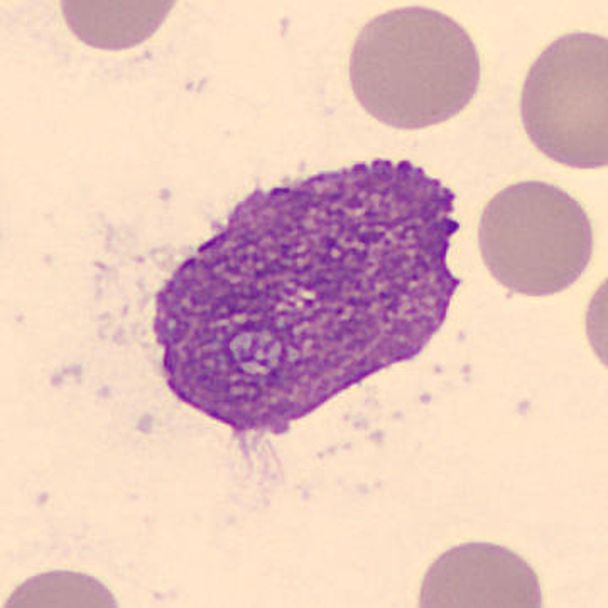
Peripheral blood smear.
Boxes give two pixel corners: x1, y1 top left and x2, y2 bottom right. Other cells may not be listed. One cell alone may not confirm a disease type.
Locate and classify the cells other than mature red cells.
Lysed cell: x1=152 y1=159 x2=457 y2=433